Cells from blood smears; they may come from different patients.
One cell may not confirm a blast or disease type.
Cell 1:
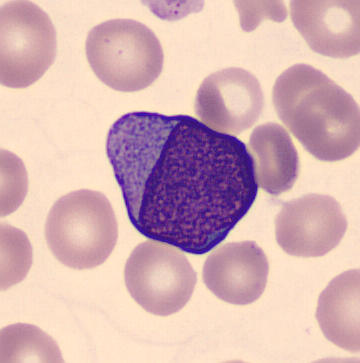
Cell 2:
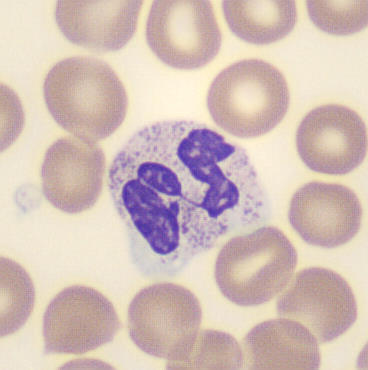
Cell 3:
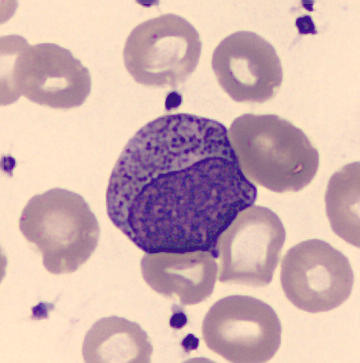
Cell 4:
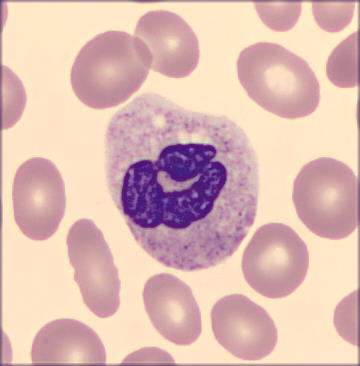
Cell 1: myeloblast
Cell 2: neutrophil
Cell 3: promyelocyte
Cell 4: neutrophil